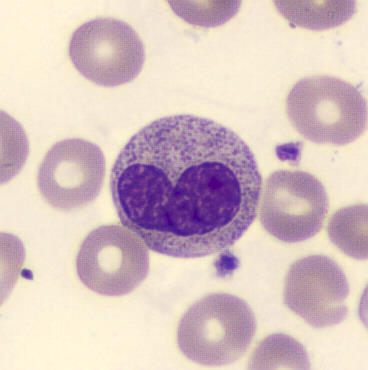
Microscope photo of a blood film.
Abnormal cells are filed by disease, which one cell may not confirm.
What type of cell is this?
Metamyelocyte.